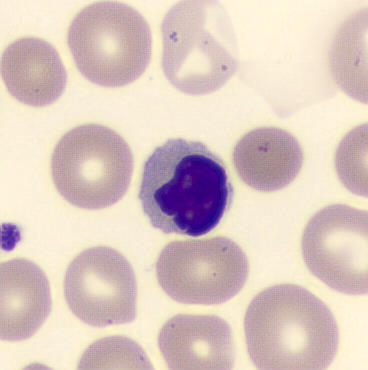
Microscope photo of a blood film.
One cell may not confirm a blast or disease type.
Classified as an erythroblast.